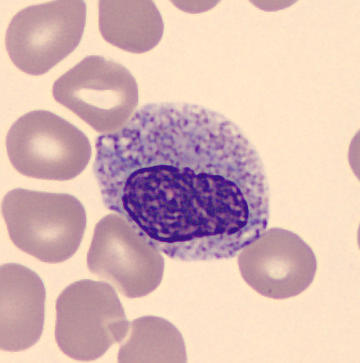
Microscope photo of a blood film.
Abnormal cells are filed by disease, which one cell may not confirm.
Classified as a metamyelocyte.